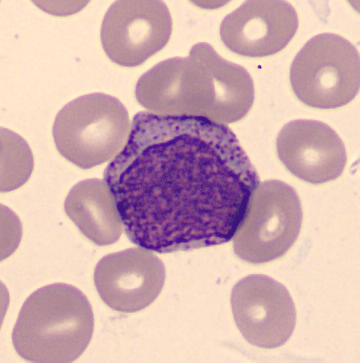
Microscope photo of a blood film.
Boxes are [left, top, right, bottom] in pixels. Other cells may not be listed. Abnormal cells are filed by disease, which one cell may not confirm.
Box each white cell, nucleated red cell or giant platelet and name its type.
Myelocyte: [103, 111, 259, 254]